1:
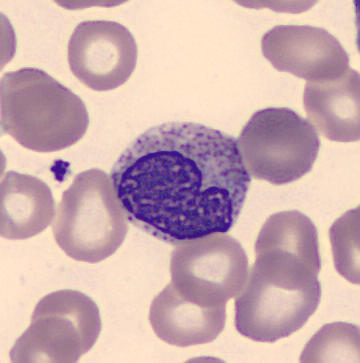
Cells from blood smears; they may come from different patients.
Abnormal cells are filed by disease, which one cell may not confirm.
Metamyelocyte.
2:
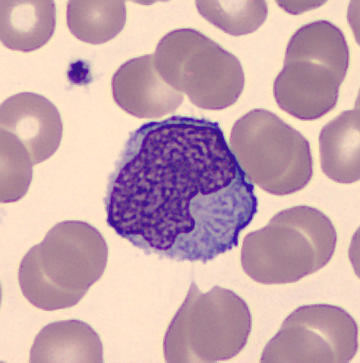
Hyperbasophilic/activated lymphocyte.
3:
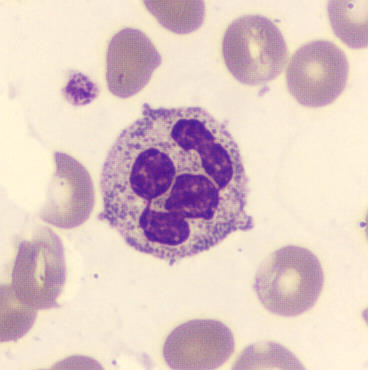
Neutrophil.
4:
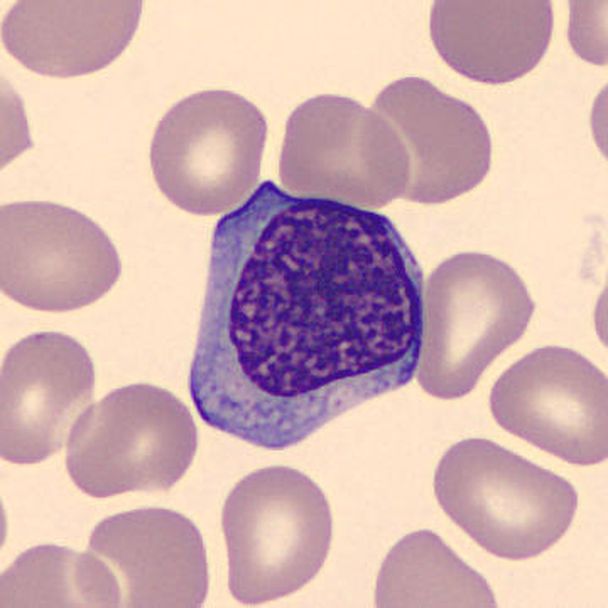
Marginal zone lymphoma cell.